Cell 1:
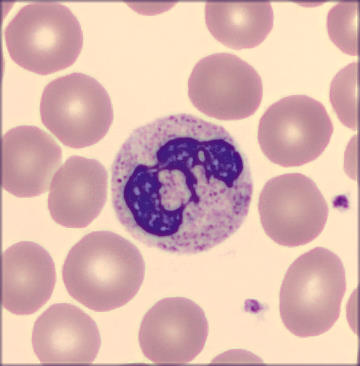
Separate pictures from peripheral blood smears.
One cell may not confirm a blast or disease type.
Neutrophil.
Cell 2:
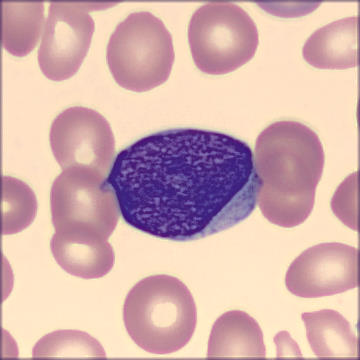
Undifferentiated blast.